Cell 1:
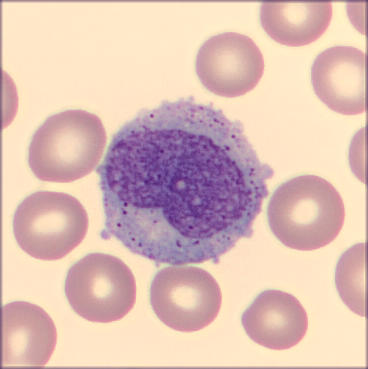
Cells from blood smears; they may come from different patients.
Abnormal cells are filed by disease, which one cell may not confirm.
Monocyte.
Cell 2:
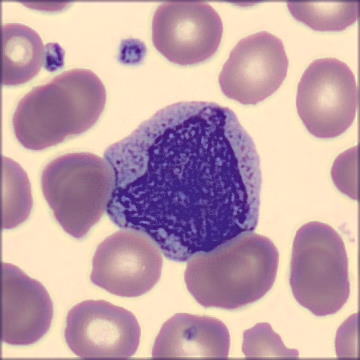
Acute promyelocytic leukemia (AML-M3) cell.